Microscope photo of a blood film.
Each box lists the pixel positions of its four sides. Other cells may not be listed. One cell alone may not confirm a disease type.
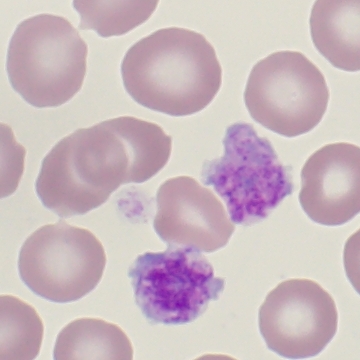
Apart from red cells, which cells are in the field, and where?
Giant platelet: left=125, top=245, right=223, bottom=325
Giant platelet: left=201, top=119, right=292, bottom=226